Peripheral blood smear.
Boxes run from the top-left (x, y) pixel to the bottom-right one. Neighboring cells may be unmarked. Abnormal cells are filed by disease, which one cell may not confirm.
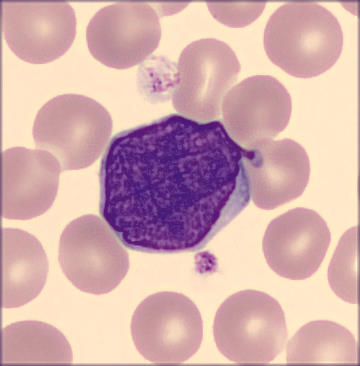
Sézary cell: (97, 113) to (248, 256)